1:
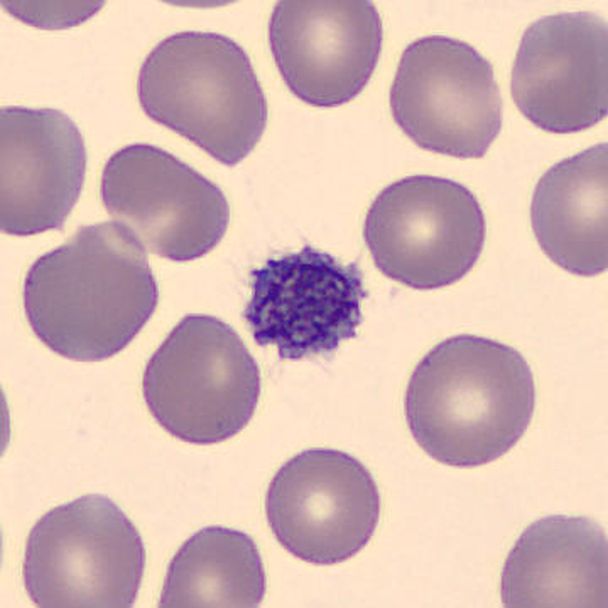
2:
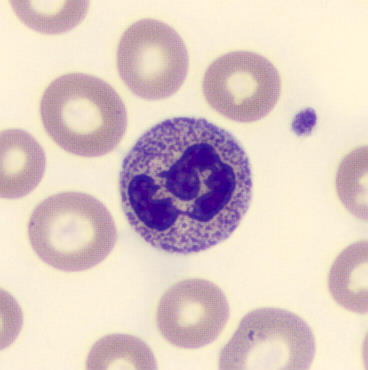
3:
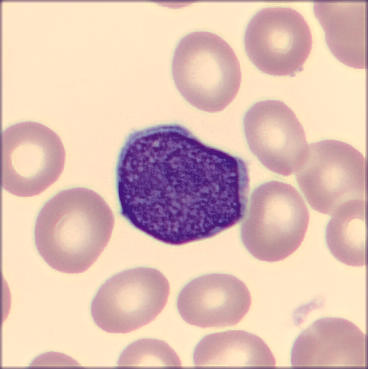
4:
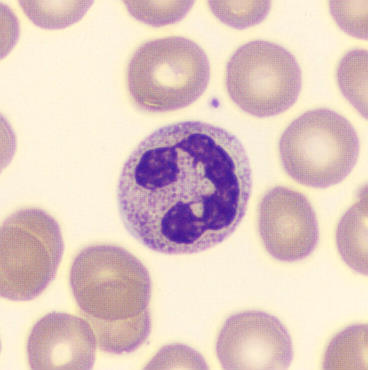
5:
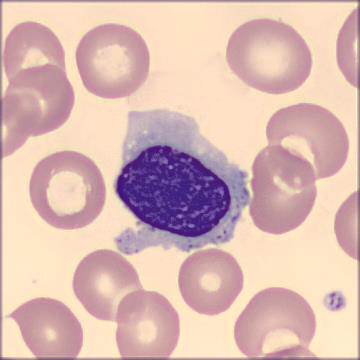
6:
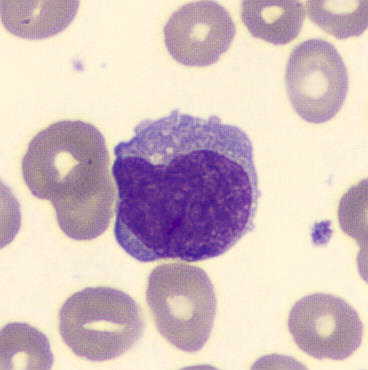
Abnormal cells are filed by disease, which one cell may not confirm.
Cells from blood smears; they may come from different patients.
1: giant platelet
2: neutrophil
3: lymphoblast
4: neutrophil
5: large granular lymphocyte
6: monoblast